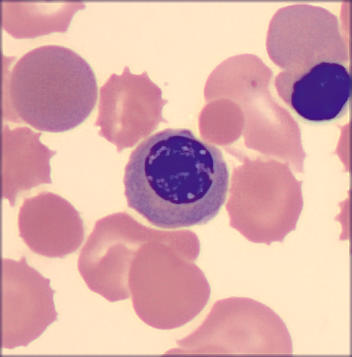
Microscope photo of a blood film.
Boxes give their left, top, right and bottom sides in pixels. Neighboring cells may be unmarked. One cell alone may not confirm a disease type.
Erythroblast: left=123, top=128, right=229, bottom=229
Erythroblast: left=274, top=59, right=351, bottom=122